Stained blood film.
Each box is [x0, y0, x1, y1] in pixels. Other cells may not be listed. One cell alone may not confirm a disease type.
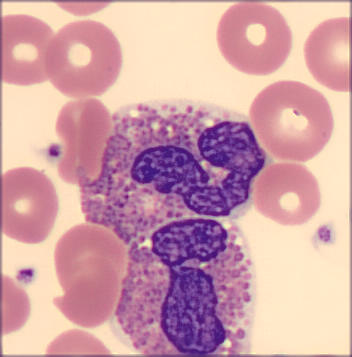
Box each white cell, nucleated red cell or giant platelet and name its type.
Eosinophil: [78, 96, 263, 328]
Eosinophil: [112, 218, 260, 357]